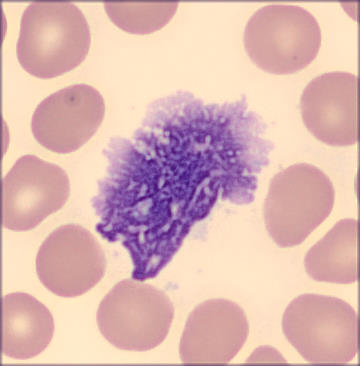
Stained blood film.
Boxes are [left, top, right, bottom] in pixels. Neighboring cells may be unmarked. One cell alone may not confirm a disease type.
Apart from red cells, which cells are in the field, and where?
Lysed cell: [93, 90, 268, 284]